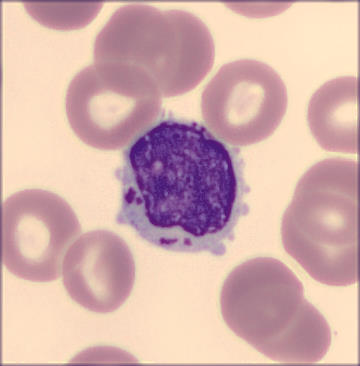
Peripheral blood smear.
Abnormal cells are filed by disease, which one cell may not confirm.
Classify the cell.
The cell is a large granular lymphocyte.